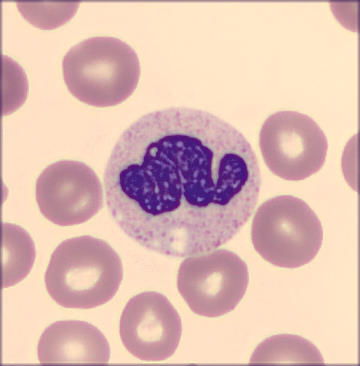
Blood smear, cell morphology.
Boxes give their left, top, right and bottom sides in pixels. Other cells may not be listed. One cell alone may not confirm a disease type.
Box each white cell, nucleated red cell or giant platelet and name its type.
Neutrophil: left=103, top=104, right=262, bottom=258